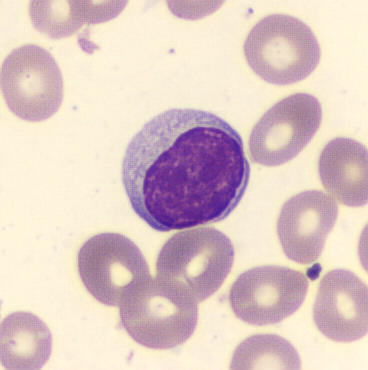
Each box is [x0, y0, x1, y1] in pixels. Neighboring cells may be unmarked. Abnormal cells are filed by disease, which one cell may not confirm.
Stained blood film.
Lymphocyte: [121, 104, 251, 234]